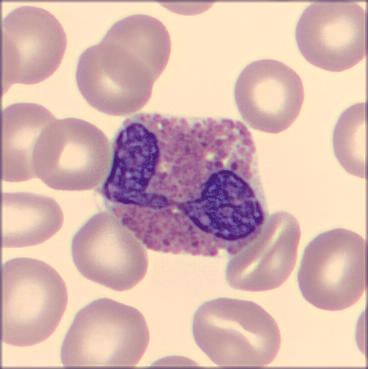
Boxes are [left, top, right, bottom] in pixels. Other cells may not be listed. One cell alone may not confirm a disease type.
Microscope photo of a blood film.
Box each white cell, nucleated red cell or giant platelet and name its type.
Eosinophil: [96, 106, 268, 258]